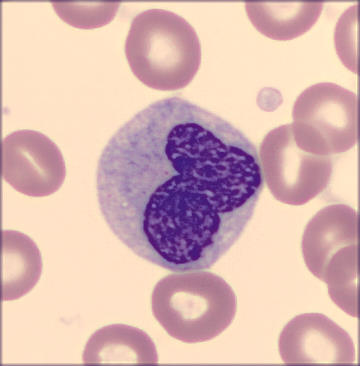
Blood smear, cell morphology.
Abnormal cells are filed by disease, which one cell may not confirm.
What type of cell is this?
This is a monocyte.